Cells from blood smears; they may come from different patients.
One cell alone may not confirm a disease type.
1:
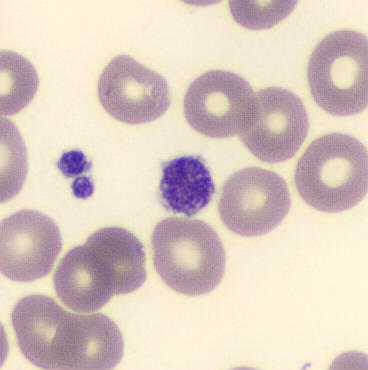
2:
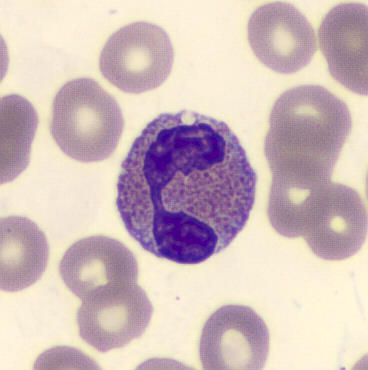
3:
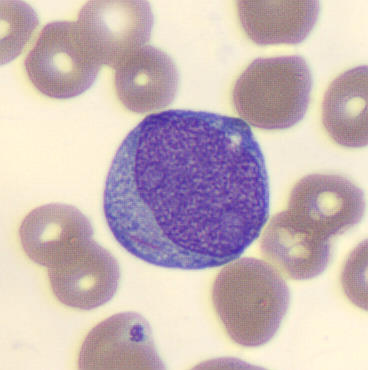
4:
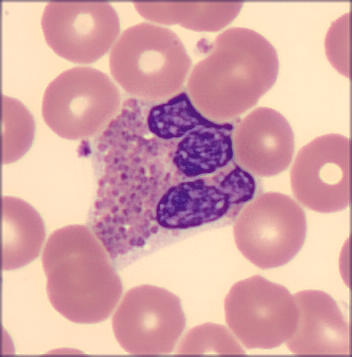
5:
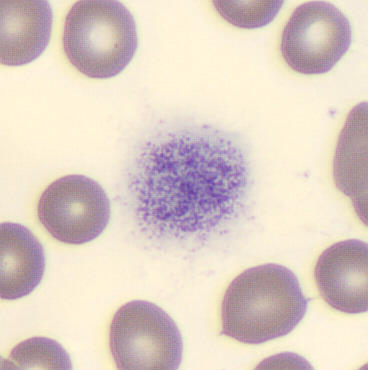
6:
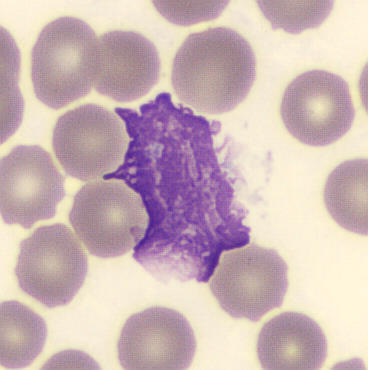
1: giant platelet
2: eosinophil
3: myeloblast
4: eosinophil
5: giant platelet
6: lysed cell